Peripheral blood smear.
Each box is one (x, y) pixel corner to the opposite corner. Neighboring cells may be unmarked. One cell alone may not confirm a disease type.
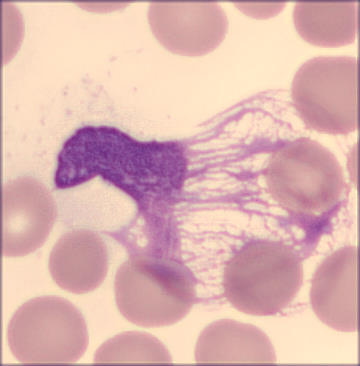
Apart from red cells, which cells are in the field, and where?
Lysed cell: (62, 91) to (350, 304)